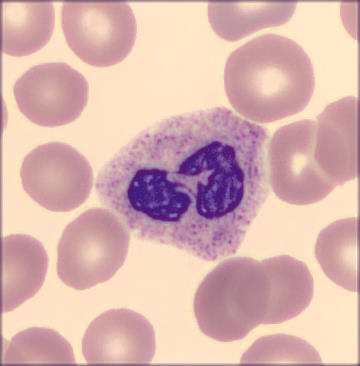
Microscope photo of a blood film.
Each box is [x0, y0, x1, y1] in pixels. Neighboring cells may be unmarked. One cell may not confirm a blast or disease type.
[94, 105, 269, 263]: neutrophil